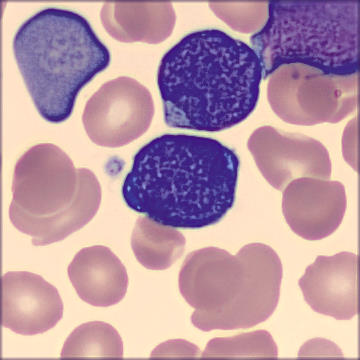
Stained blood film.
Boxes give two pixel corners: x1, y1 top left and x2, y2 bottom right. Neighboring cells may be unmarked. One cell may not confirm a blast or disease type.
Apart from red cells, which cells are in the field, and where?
Lymphoblast: x1=122 y1=131 x2=241 y2=231
Lymphoblast: x1=156 y1=27 x2=262 y2=134
Lymphoblast: x1=262 y1=0 x2=352 y2=78
3 cells are marked: lymphoblast (3).